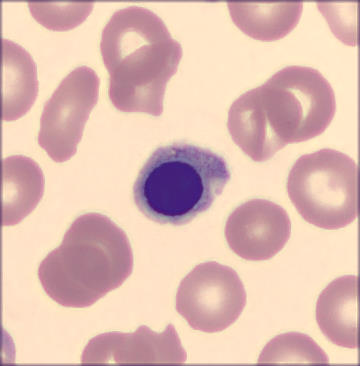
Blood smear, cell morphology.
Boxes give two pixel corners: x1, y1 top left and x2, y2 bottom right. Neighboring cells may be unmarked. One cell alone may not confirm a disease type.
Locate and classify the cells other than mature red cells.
Erythroblast: x1=132 y1=142 x2=231 y2=225